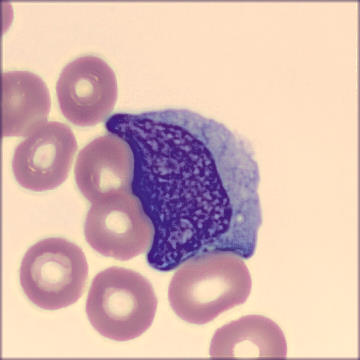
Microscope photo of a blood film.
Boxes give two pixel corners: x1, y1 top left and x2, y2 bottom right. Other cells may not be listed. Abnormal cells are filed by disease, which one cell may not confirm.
Undifferentiated blast: x1=103 y1=105 x2=264 y2=271